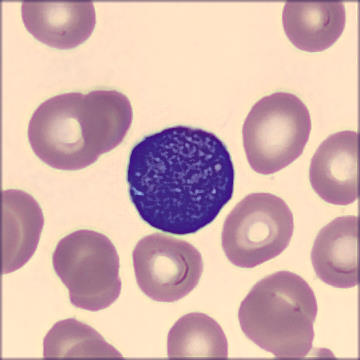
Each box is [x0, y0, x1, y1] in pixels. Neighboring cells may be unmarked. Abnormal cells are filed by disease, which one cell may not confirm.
Stained blood film.
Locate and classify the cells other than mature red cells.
Undifferentiated blast: [125, 123, 236, 234]